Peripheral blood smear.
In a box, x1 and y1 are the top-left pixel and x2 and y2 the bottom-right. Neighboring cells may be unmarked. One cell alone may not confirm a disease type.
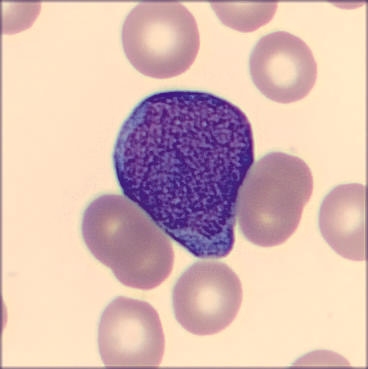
Myeloblast: x1=109 y1=88 x2=254 y2=258